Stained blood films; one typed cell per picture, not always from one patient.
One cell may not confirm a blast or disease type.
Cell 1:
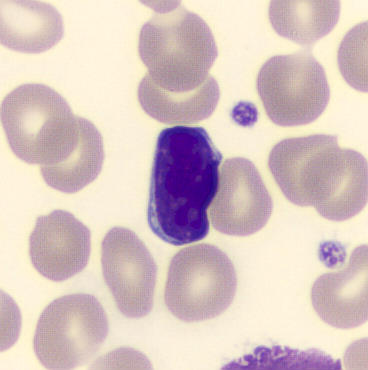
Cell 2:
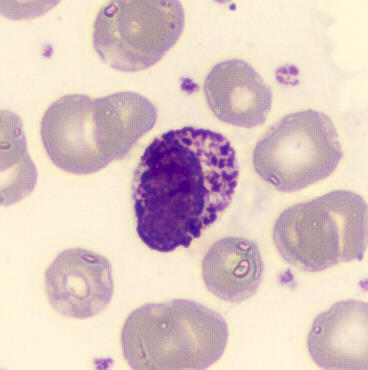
Cell 1: chronic lymphocytic leukemia cell
Cell 2: basophil